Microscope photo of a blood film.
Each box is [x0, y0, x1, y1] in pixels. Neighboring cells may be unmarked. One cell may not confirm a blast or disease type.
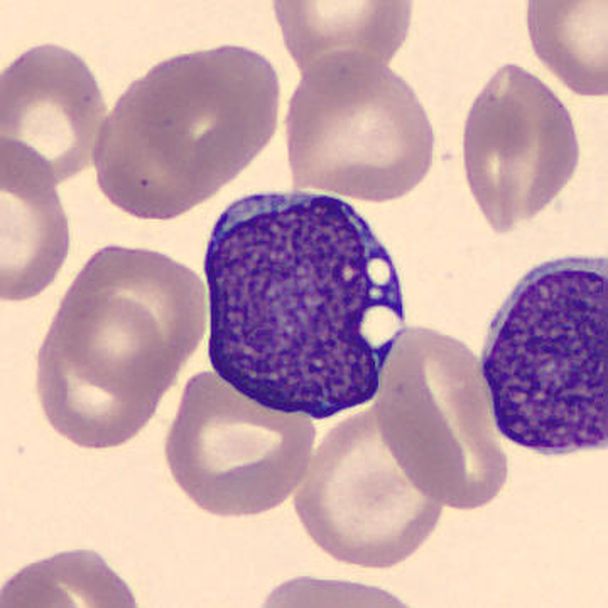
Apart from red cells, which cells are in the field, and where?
Myeloblast: [205, 192, 404, 423]
Monoblast: [470, 228, 608, 460]